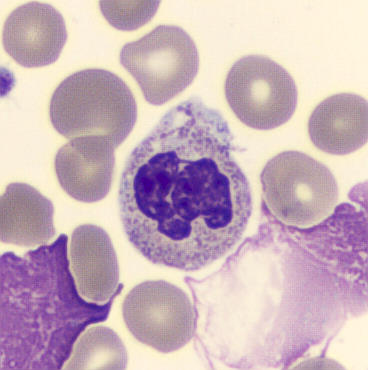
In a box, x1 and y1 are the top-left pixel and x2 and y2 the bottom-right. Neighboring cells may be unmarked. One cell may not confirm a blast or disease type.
Peripheral blood smear.
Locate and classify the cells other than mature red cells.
Neutrophil: x1=114 y1=101 x2=257 y2=272